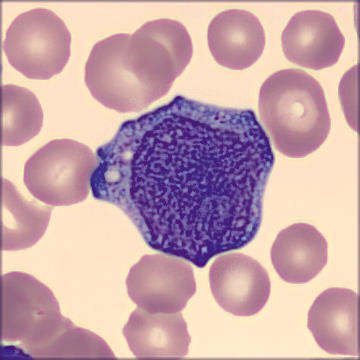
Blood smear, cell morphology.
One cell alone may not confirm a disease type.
Classified as a lymphoblast.